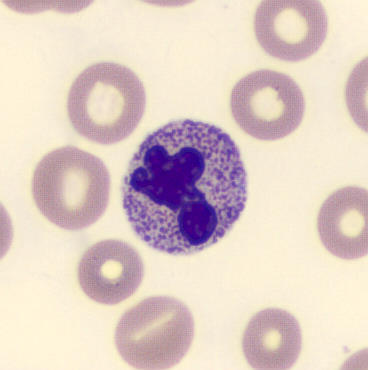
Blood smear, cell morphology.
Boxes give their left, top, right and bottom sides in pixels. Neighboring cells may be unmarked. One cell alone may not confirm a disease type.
Neutrophil: left=118, top=116, right=252, bottom=258